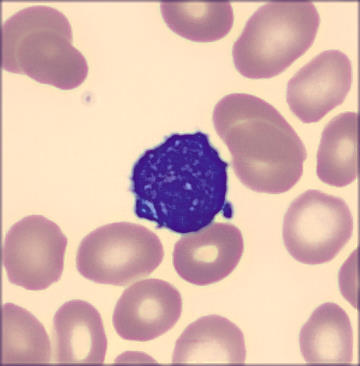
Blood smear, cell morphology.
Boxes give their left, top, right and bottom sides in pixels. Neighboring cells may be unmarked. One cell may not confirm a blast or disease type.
Lymphocyte: left=127, top=129, right=229, bottom=234